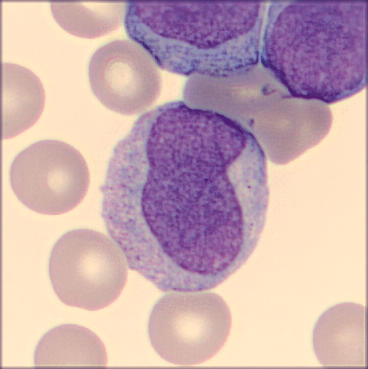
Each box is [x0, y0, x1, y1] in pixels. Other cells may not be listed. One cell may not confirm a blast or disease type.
Peripheral blood smear.
3 cells are marked: monoblast (3).
[97, 94, 268, 296]: monoblast
[105, 3, 236, 56]: monoblast
[253, 5, 350, 104]: monoblast